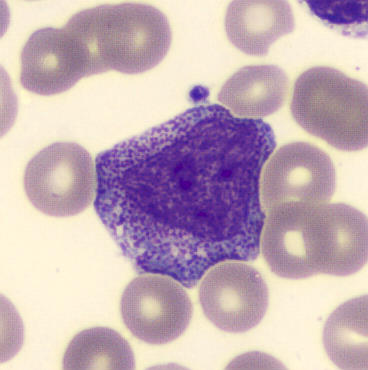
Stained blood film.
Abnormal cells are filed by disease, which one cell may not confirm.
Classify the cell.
This is a promyelocyte.